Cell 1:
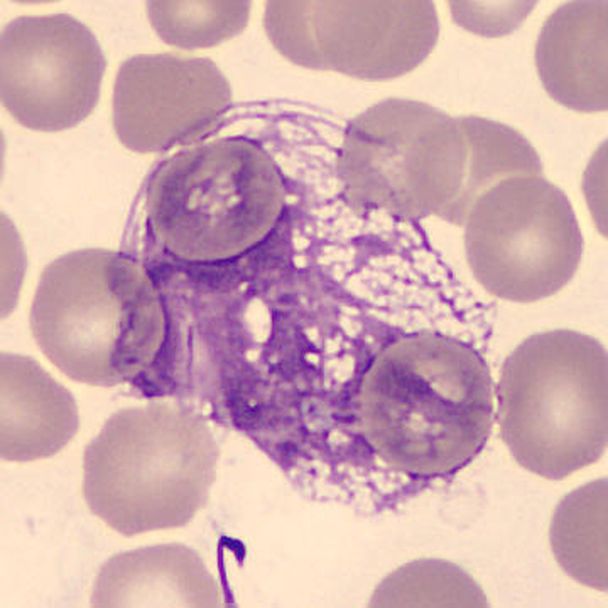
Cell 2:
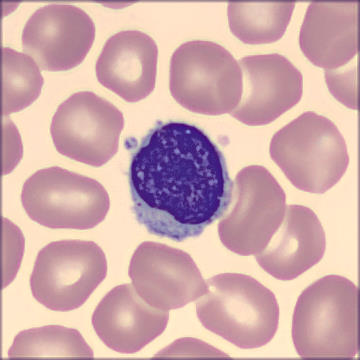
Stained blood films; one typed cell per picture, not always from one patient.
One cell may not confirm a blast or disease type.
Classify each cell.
Cell 1: lysed cell
Cell 2: large granular lymphocyte